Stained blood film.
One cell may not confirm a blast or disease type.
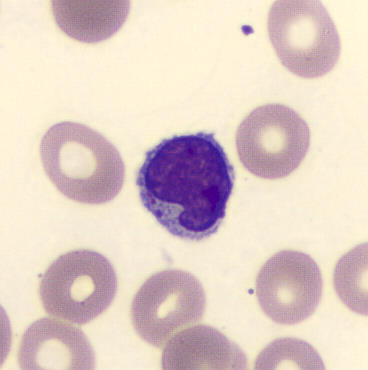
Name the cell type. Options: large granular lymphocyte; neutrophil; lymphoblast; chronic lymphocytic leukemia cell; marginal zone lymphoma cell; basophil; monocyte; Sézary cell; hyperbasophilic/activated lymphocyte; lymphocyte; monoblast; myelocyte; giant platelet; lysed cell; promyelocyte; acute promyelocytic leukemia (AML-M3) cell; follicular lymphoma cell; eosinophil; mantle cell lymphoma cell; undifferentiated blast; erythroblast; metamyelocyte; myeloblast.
This is a lymphocyte.